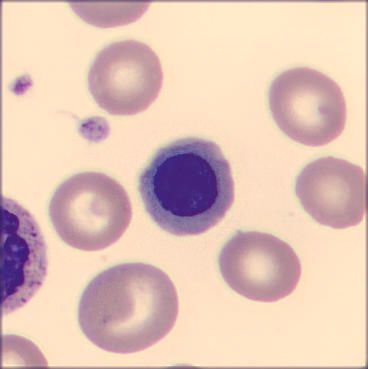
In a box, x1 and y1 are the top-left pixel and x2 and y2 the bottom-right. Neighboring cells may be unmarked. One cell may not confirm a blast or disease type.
Blood smear, cell morphology.
x1=138 y1=135 x2=234 y2=237: erythroblast